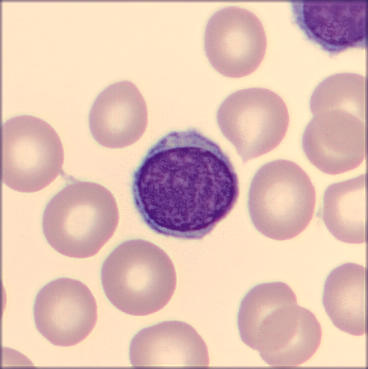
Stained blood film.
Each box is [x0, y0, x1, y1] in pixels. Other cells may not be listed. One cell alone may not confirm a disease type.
Marginal zone lymphoma cell: [130, 126, 239, 240]